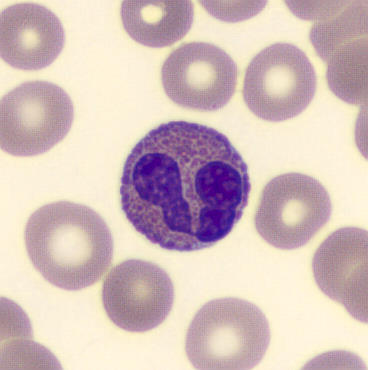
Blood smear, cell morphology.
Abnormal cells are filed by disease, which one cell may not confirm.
The cell is an eosinophil.